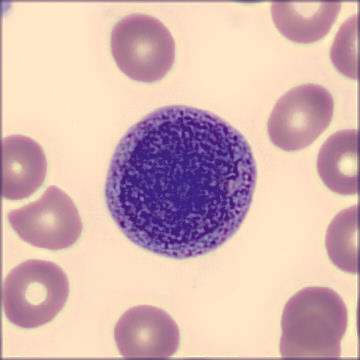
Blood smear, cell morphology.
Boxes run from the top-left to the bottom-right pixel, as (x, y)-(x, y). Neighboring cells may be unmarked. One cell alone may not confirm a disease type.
Acute promyelocytic leukemia (AML-M3) cell: (103, 104)-(258, 260)